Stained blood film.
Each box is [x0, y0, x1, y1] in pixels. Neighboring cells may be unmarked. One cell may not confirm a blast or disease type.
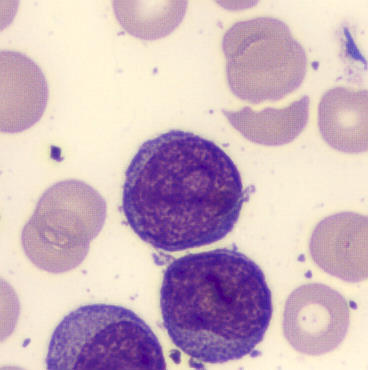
Lymphoblast: [119, 126, 248, 254]
Lymphoblast: [157, 246, 275, 367]